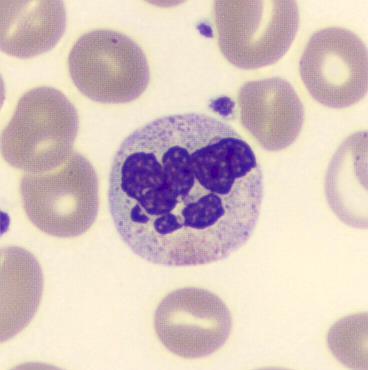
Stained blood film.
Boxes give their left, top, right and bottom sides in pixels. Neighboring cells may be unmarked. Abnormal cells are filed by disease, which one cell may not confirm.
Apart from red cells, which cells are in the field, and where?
Neutrophil: left=105, top=110, right=267, bottom=269